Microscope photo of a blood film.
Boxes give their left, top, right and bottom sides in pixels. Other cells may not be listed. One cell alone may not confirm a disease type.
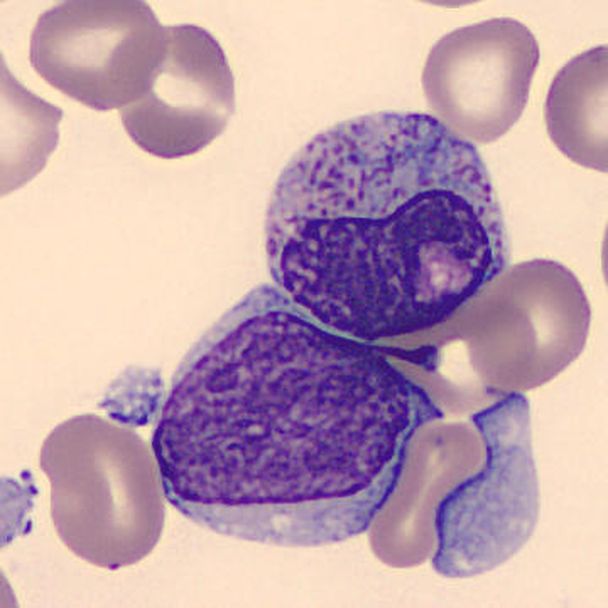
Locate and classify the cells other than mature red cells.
Monoblast: left=152, top=285, right=442, bottom=549
Monocyte: left=244, top=112, right=532, bottom=280